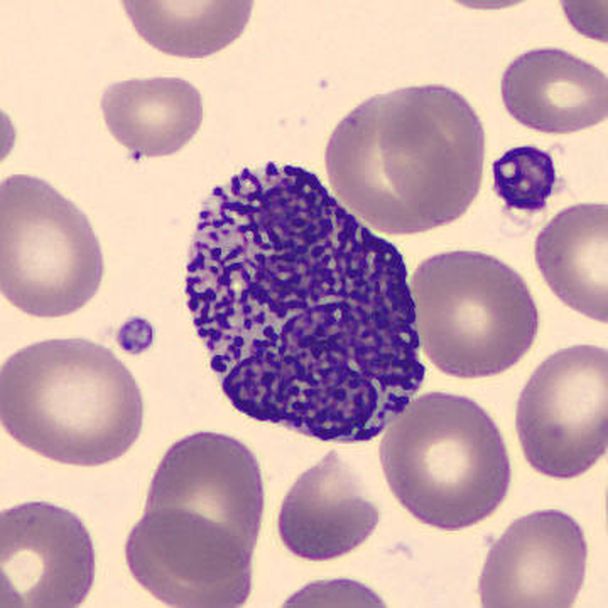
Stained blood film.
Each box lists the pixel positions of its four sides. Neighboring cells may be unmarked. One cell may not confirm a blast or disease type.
Basophil: left=182, top=160, right=422, bottom=446